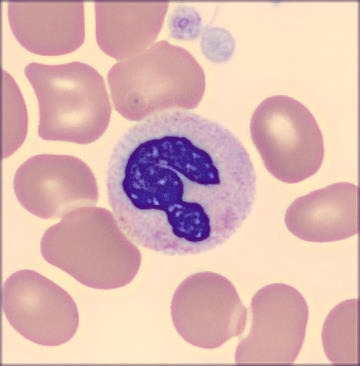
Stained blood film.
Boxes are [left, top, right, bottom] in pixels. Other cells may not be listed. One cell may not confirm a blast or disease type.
Neutrophil: [105, 110, 257, 258]